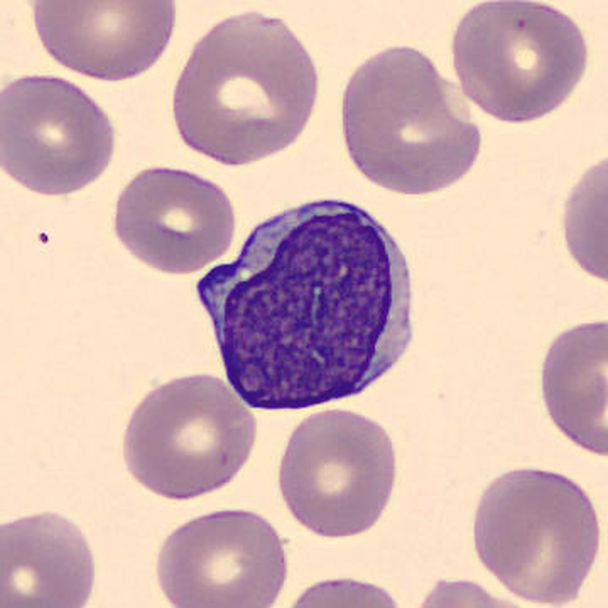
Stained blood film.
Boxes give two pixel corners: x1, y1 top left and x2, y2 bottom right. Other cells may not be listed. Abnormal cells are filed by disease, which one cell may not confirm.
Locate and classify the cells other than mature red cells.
Marginal zone lymphoma cell: x1=200 y1=196 x2=418 y2=413